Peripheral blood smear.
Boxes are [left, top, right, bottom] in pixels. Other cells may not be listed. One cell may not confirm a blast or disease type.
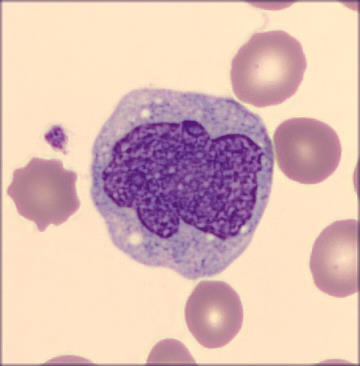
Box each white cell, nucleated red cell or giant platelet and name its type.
Monocyte: [88, 82, 275, 282]